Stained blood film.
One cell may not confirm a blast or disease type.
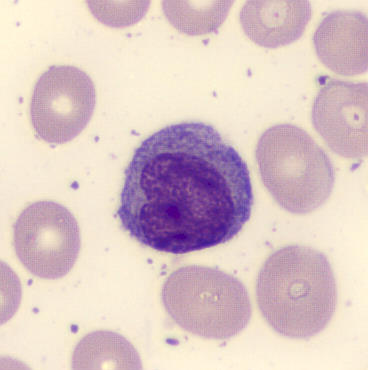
Cell type: lymphoblast.